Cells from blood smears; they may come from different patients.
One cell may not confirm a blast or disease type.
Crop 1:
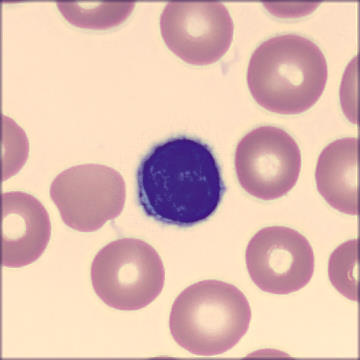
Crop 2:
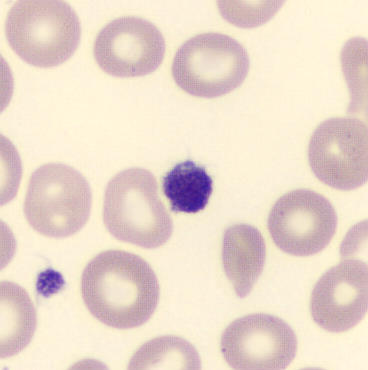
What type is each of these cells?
Crop 1: chronic lymphocytic leukemia cell
Crop 2: giant platelet